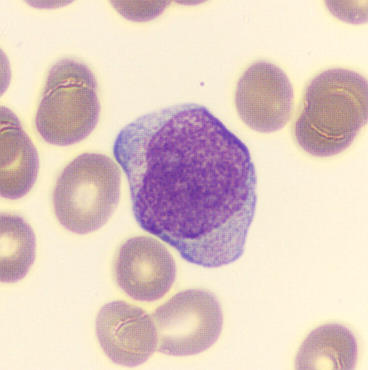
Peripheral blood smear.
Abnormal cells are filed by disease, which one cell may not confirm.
Cell type: acute promyelocytic leukemia (AML-M3) cell.